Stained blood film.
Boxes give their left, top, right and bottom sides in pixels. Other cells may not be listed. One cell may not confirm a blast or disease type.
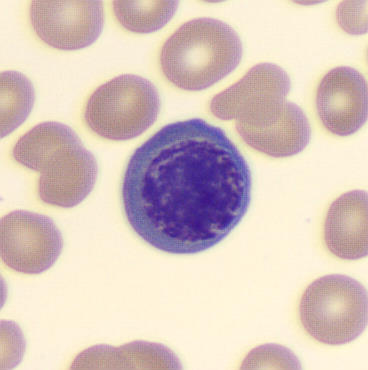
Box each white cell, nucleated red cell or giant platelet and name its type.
Erythroblast: left=118, top=116, right=257, bottom=260